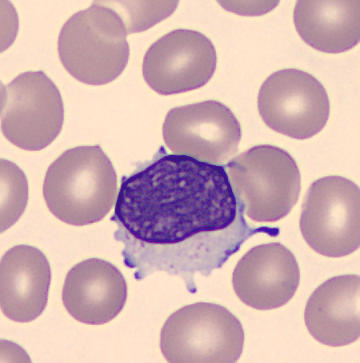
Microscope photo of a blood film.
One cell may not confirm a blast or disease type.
Classified as a large granular lymphocyte.